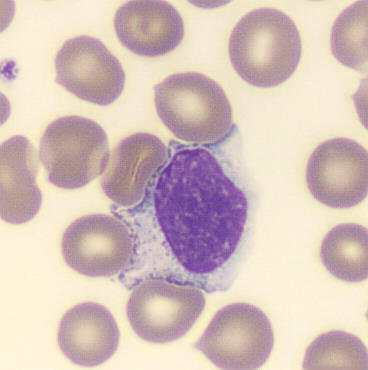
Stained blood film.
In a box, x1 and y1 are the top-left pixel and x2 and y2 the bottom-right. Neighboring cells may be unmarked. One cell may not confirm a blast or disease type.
Large granular lymphocyte: x1=134 y1=133 x2=257 y2=294